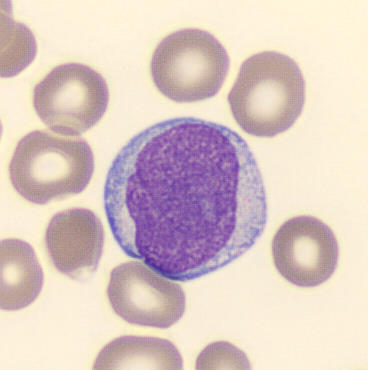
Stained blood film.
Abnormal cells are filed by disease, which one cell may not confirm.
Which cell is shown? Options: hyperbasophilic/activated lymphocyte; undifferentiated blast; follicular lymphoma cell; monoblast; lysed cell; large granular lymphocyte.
This is a monoblast.